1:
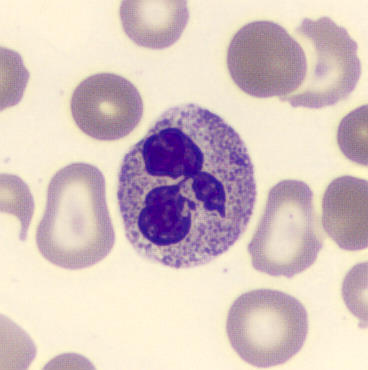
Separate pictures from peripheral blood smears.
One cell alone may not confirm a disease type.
Neutrophil.
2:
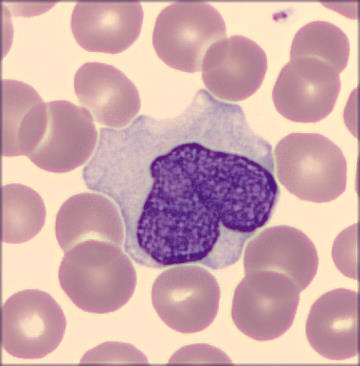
Monocyte.
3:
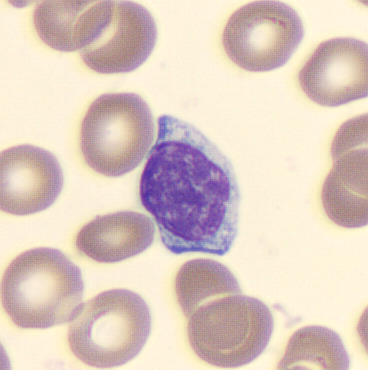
Chronic lymphocytic leukemia cell.
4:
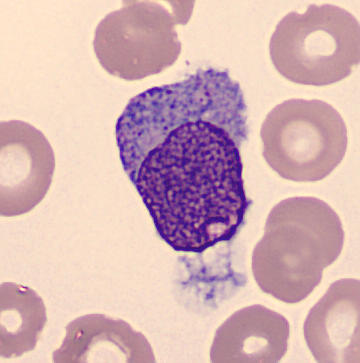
Monoblast.
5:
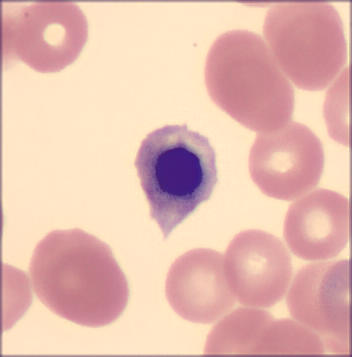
Erythroblast.
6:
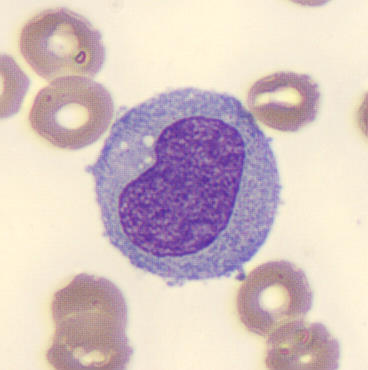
Monoblast.
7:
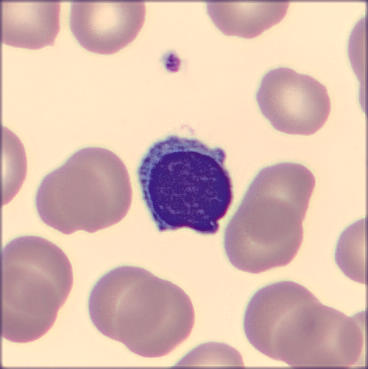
Lymphocyte.
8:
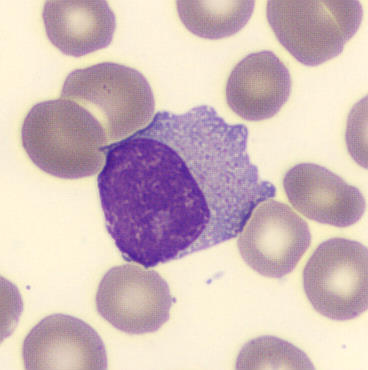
Hyperbasophilic/activated lymphocyte.